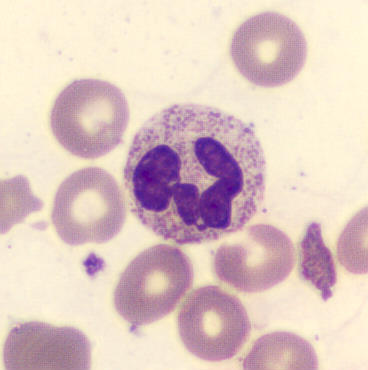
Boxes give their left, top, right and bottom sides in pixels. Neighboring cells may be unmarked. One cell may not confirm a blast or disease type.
Peripheral blood smear.
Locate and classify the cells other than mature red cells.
Neutrophil: left=121, top=100, right=267, bottom=245